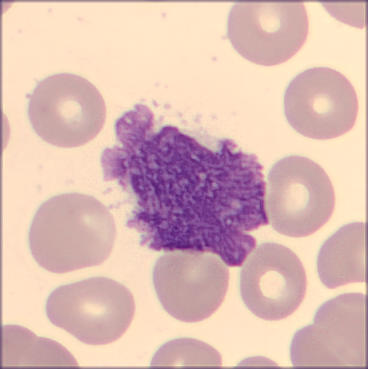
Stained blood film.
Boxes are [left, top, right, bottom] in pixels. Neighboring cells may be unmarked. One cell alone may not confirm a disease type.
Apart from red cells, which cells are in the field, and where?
Lysed cell: [100, 105, 267, 270]